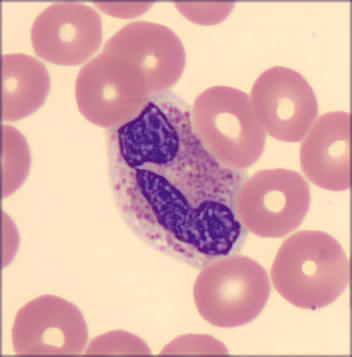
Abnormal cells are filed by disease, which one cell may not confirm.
Blood smear, cell morphology.
Cell type: eosinophil.